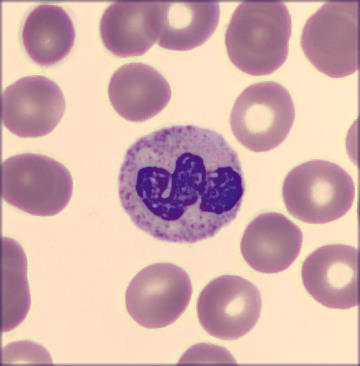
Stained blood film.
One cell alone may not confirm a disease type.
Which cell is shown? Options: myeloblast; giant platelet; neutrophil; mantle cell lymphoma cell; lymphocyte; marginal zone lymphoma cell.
The cell is a neutrophil.